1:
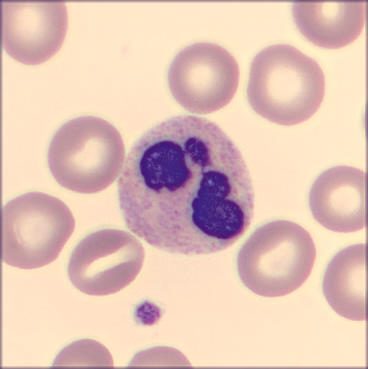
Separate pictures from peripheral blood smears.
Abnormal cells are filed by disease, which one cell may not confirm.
Neutrophil.
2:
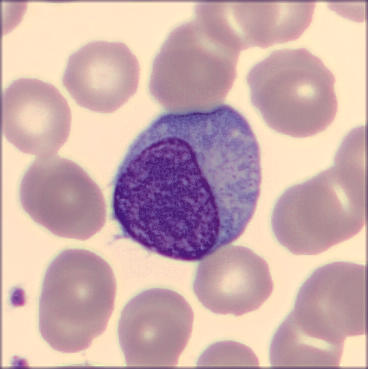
Hyperbasophilic/activated lymphocyte.